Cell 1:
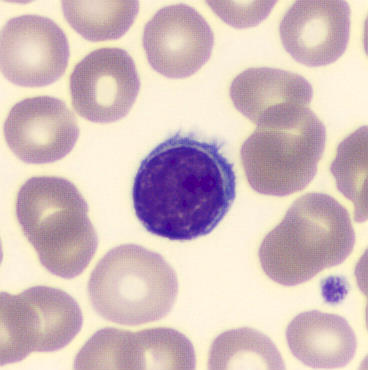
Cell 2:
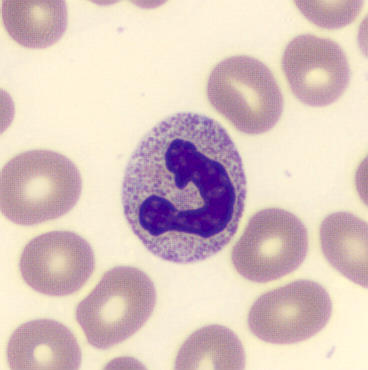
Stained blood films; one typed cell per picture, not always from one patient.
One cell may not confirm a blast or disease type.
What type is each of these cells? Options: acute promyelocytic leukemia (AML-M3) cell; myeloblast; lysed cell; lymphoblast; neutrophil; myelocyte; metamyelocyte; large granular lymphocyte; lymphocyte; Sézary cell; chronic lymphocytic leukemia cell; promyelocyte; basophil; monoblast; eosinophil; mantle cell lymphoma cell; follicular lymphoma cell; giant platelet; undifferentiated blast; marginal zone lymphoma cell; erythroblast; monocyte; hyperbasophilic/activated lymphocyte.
Cell 1: marginal zone lymphoma cell
Cell 2: neutrophil